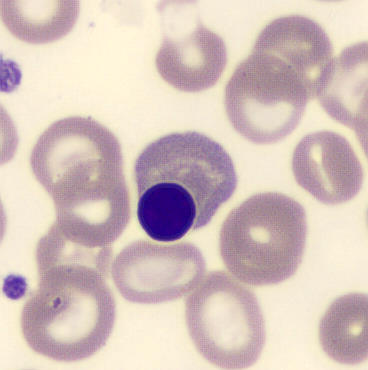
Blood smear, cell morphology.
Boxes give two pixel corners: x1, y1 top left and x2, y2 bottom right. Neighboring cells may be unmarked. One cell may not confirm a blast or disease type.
Erythroblast: x1=133 y1=127 x2=238 y2=240